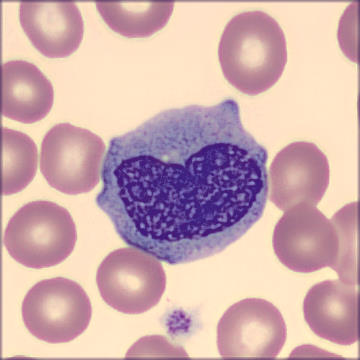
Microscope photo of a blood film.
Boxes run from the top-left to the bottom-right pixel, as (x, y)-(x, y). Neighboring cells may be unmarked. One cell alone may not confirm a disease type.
(96, 101)-(271, 266): monocyte